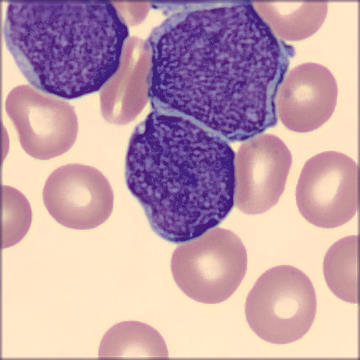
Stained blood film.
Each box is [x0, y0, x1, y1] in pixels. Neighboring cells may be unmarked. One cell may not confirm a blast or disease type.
Undifferentiated blast: [16, 0, 127, 102]
Undifferentiated blast: [124, 109, 237, 245]
Monoblast: [148, 0, 285, 144]
3 cells are marked: undifferentiated blast (2) and monoblast (1).